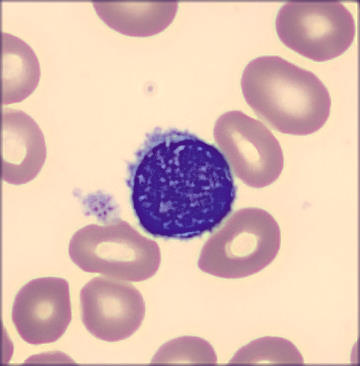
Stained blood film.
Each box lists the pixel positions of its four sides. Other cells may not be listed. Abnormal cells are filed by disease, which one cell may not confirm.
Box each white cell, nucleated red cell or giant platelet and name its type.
Lymphocyte: left=125, top=125, right=236, bottom=240